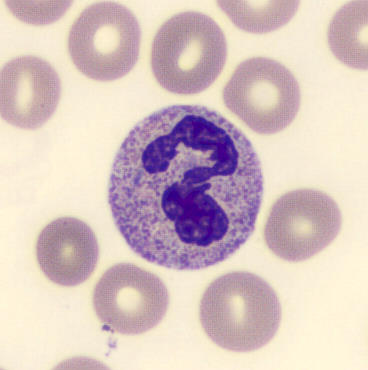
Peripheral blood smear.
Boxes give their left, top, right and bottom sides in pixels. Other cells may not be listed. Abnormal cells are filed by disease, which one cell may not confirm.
Neutrophil: left=103, top=101, right=266, bottom=273